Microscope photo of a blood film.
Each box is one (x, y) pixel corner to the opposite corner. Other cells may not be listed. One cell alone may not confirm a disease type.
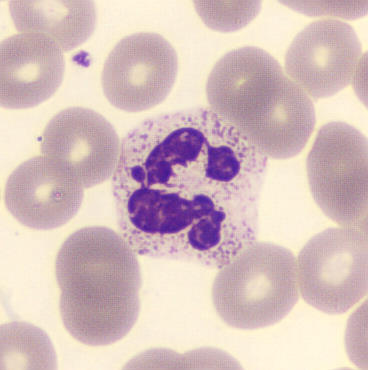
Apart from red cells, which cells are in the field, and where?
Neutrophil: (110, 105) to (269, 271)